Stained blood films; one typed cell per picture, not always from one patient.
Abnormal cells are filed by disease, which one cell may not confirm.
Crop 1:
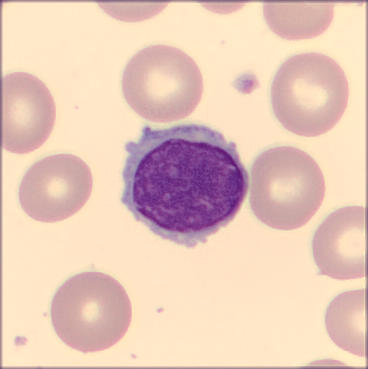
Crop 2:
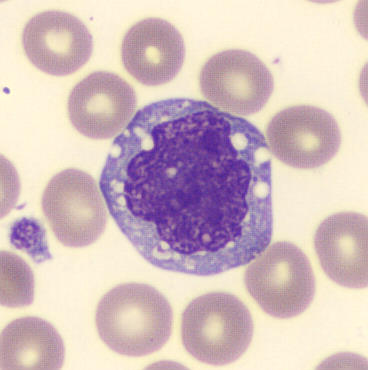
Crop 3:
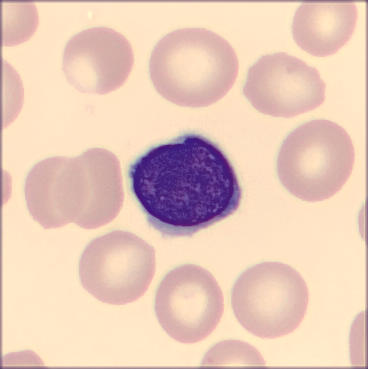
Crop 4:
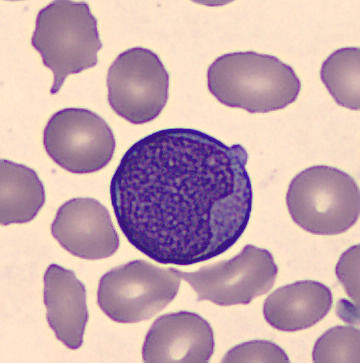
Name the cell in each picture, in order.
Crop 1: lymphocyte
Crop 2: monocyte
Crop 3: Sézary cell
Crop 4: myeloblast